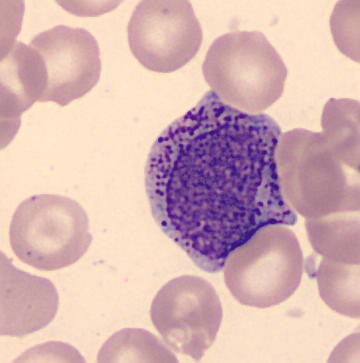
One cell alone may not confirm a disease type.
Peripheral blood smear.
Classified as a promyelocyte.